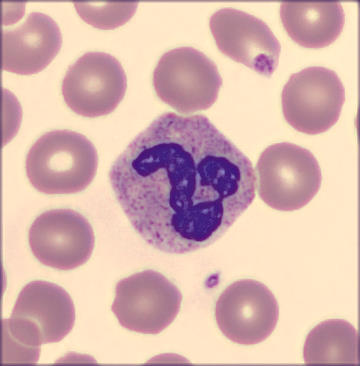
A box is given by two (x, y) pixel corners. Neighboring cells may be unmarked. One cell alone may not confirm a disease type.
Microscope photo of a blood film.
Neutrophil: (108, 111)-(256, 257)